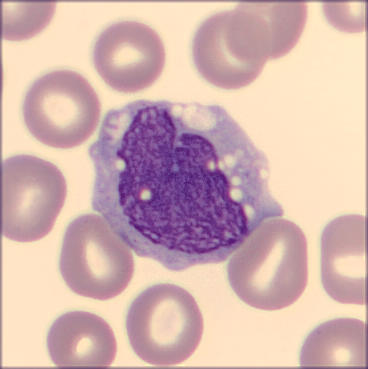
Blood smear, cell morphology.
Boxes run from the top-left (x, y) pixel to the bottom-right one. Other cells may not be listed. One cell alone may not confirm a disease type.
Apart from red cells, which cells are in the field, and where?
Monocyte: (88, 95) to (275, 272)